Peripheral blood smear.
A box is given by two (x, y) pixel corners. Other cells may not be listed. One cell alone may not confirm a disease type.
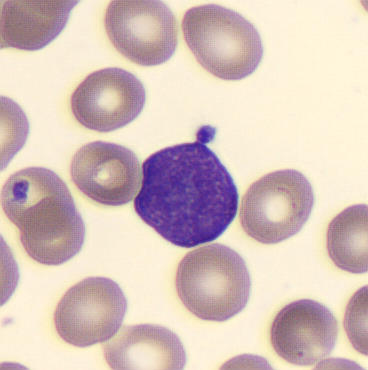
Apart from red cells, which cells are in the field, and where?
Lymphoblast: (133, 136)-(241, 249)